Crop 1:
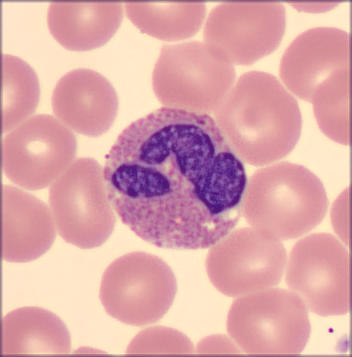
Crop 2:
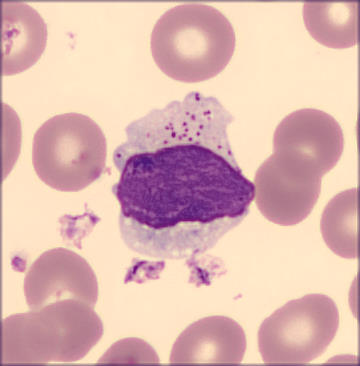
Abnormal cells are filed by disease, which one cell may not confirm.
Cells from blood smears; they may come from different patients.
Crop 1: eosinophil
Crop 2: large granular lymphocyte